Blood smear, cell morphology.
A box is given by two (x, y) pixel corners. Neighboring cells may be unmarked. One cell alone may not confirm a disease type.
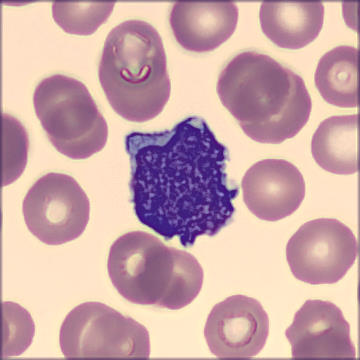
(125, 113)-(238, 245): lymphoblast